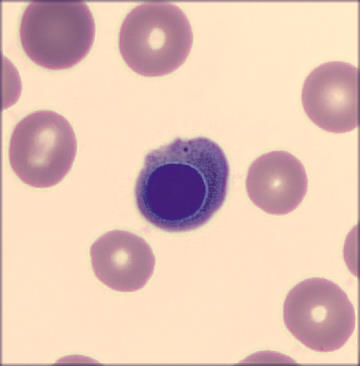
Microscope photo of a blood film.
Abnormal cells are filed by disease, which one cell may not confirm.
Erythroblast.